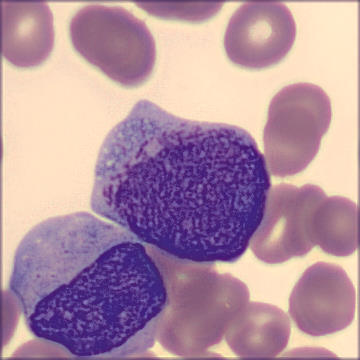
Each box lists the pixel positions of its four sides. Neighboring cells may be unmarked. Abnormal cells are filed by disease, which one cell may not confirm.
Microscope photo of a blood film.
Monocyte: left=8, top=225, right=179, bottom=332
Acute promyelocytic leukemia (AML-M3) cell: left=89, top=102, right=267, bottom=265